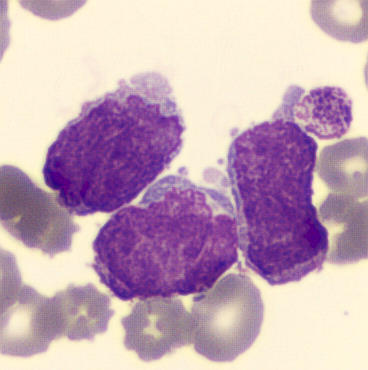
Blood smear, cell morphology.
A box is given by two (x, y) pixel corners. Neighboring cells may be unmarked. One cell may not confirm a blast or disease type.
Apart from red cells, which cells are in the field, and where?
3 cells are marked: acute promyelocytic leukemia (AML-M3) cell (3).
Acute promyelocytic leukemia (AML-M3) cell: (42, 69)-(188, 215)
Acute promyelocytic leukemia (AML-M3) cell: (92, 173)-(240, 302)
Acute promyelocytic leukemia (AML-M3) cell: (224, 90)-(323, 288)